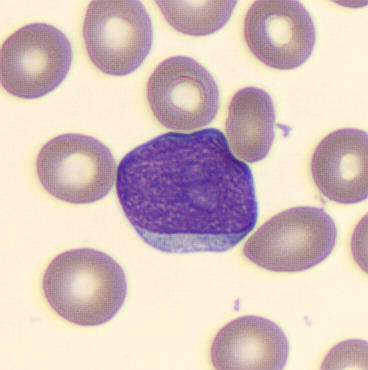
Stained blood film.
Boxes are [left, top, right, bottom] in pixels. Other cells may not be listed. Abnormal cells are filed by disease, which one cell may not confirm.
[114, 125, 261, 257]: lymphoblast